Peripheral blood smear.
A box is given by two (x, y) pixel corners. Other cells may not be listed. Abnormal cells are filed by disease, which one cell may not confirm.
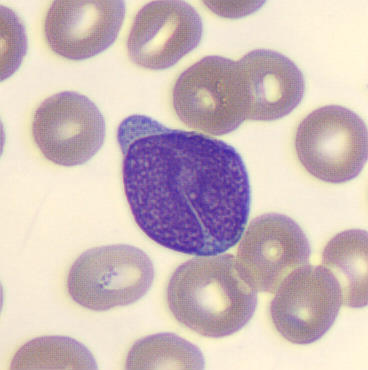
Myeloblast: (115, 113)-(256, 258)